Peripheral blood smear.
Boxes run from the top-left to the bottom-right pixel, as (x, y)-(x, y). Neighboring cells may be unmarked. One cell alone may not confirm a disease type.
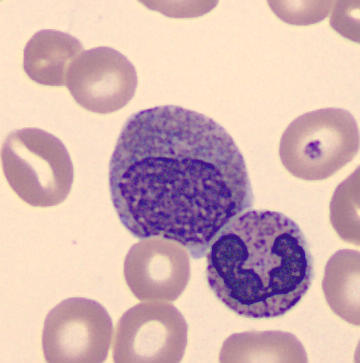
Myelocyte: (107, 100)-(251, 257)